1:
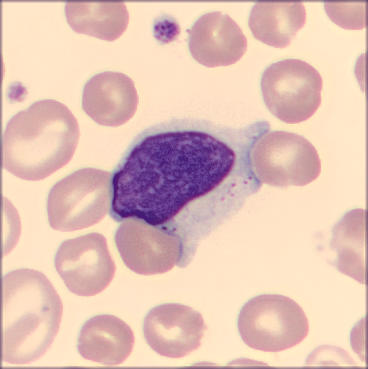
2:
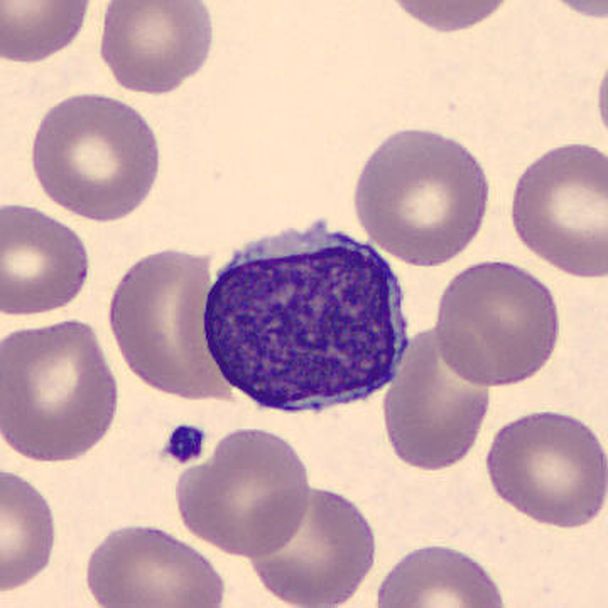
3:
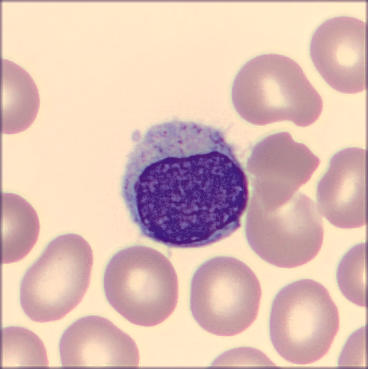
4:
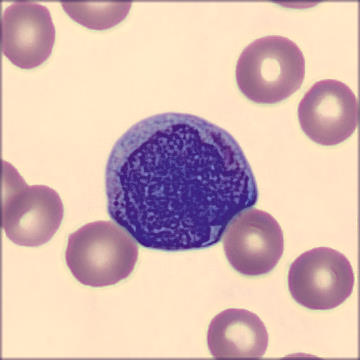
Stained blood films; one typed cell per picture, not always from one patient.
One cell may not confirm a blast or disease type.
1: large granular lymphocyte
2: lymphocyte
3: chronic lymphocytic leukemia cell
4: acute promyelocytic leukemia (AML-M3) cell